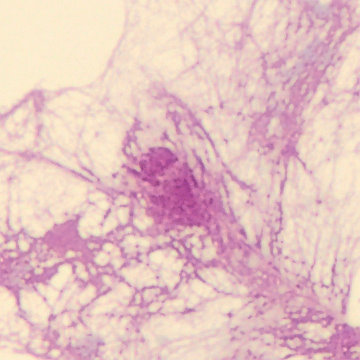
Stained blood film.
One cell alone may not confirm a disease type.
Classified as a lysed cell.